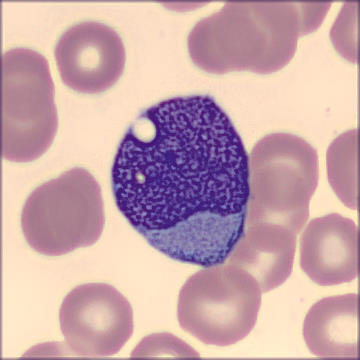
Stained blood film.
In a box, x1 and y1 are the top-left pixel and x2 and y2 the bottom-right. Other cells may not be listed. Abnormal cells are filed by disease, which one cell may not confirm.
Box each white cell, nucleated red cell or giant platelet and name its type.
Myeloblast: x1=109 y1=95 x2=251 y2=267